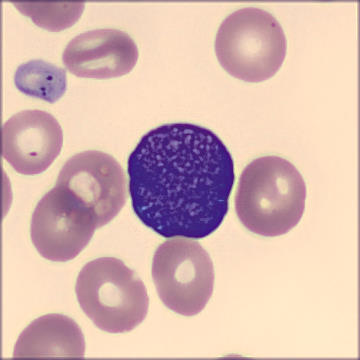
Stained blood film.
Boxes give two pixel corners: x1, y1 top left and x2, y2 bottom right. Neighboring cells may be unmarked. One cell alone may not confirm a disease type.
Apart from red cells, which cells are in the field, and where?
Undifferentiated blast: x1=126 y1=120 x2=235 y2=239